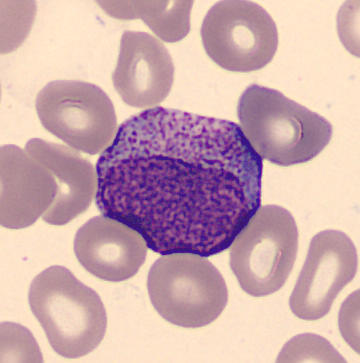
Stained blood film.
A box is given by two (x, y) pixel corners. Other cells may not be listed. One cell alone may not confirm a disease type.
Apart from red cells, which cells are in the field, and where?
Promyelocyte: (95, 102)-(262, 257)